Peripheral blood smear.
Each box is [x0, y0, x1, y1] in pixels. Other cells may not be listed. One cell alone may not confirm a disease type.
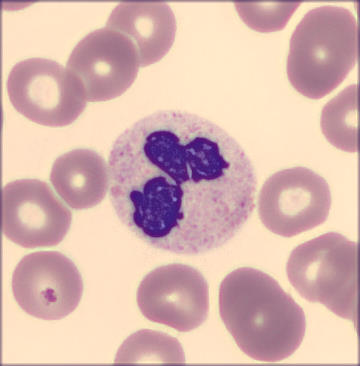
Neutrophil: [108, 106, 256, 256]